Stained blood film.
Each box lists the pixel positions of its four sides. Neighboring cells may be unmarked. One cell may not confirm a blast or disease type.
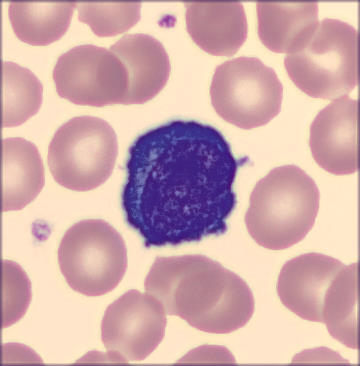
left=121, top=116, right=238, bottom=249: hyperbasophilic/activated lymphocyte